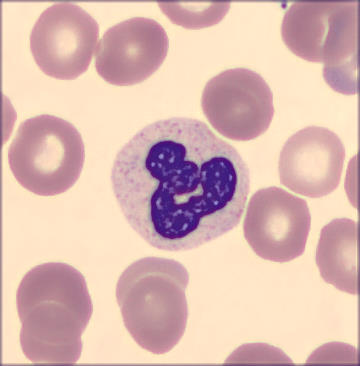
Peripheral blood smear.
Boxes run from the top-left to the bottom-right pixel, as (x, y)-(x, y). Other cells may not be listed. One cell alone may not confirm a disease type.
(109, 116)-(250, 255): neutrophil